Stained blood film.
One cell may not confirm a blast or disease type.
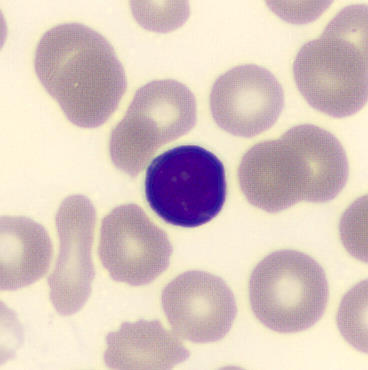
Chronic lymphocytic leukemia cell.